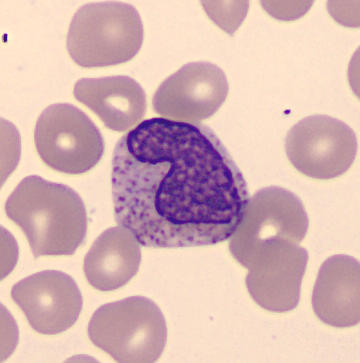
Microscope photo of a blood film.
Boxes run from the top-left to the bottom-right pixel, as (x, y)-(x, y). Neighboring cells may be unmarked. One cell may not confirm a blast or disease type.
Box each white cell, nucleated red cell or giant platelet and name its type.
Metamyelocyte: (107, 115)-(248, 249)